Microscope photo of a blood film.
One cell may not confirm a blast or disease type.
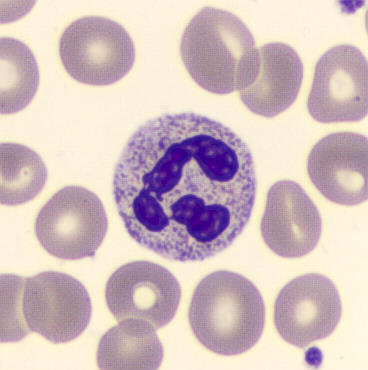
This is a neutrophil.